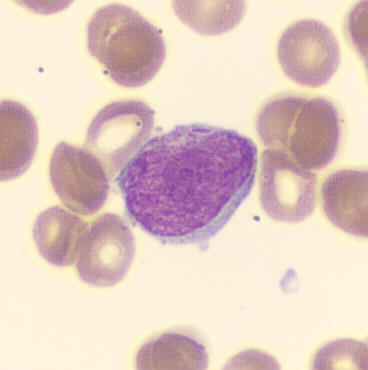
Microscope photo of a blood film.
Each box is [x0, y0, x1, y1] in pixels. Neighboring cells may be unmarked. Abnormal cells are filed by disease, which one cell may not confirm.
[117, 118, 261, 249]: acute promyelocytic leukemia (AML-M3) cell